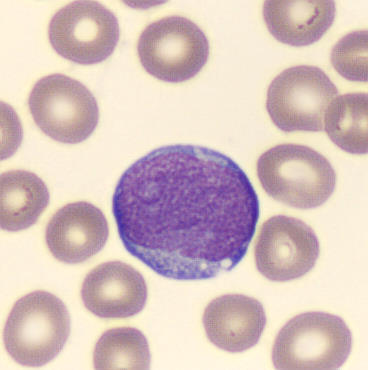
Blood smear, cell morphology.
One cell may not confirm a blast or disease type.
Cell type: undifferentiated blast.